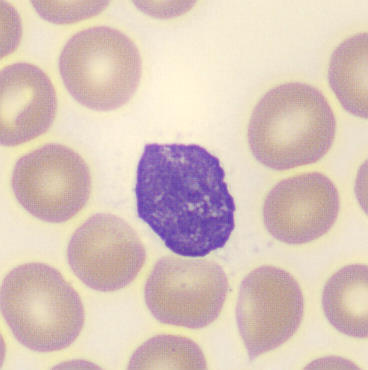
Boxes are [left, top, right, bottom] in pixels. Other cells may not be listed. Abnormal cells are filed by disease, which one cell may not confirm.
Microscope photo of a blood film.
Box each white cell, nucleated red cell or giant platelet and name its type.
Lysed cell: [131, 137, 239, 258]